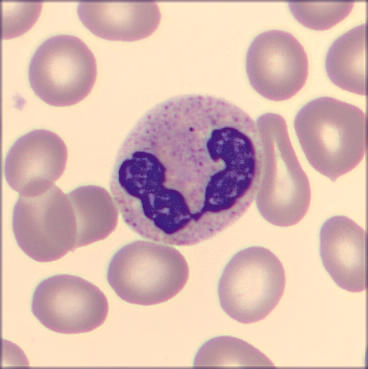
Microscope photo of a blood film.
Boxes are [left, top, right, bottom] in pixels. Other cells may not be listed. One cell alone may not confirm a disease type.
[110, 93, 263, 247]: neutrophil